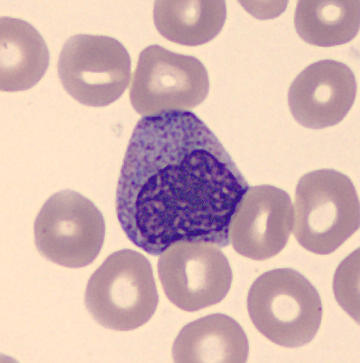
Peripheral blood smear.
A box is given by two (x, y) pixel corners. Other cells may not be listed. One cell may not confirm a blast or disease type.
(112, 108)-(249, 258): myelocyte